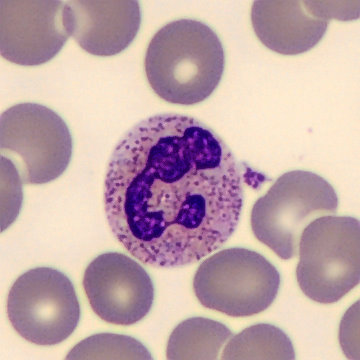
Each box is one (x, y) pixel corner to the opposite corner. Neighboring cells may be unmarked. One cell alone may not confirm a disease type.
Stained blood film.
Neutrophil: (100, 112) to (245, 271)